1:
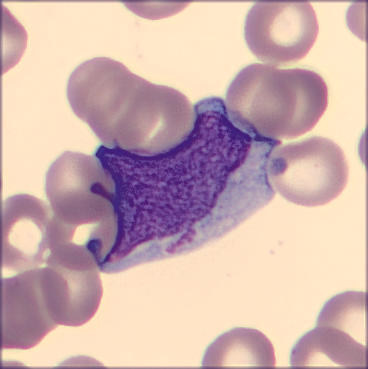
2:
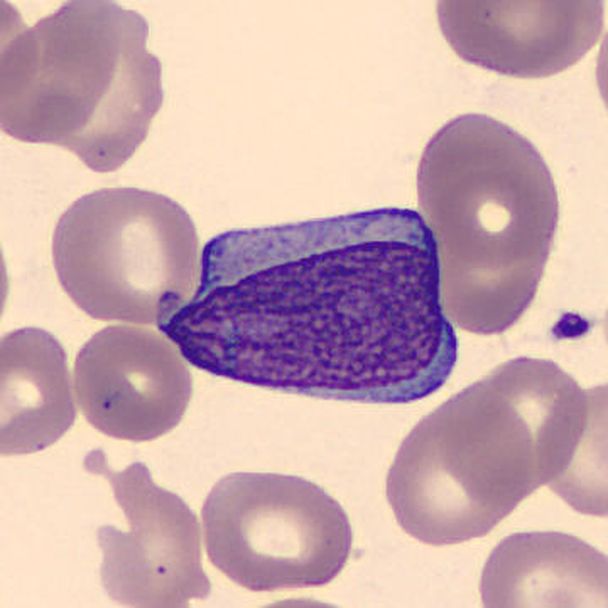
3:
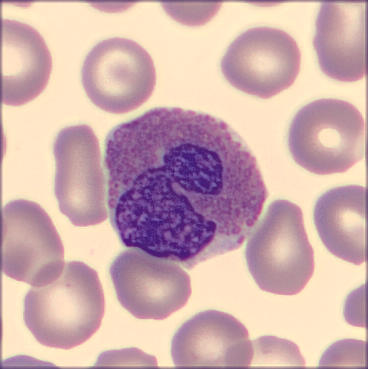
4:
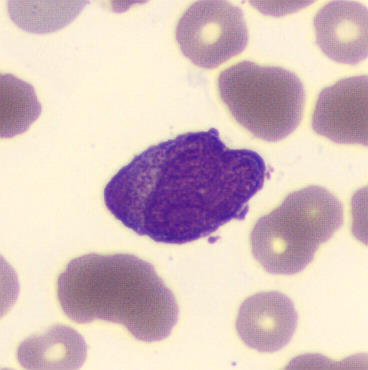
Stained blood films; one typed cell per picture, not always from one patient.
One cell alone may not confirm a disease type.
1: myeloblast
2: myeloblast
3: eosinophil
4: acute promyelocytic leukemia (AML-M3) cell